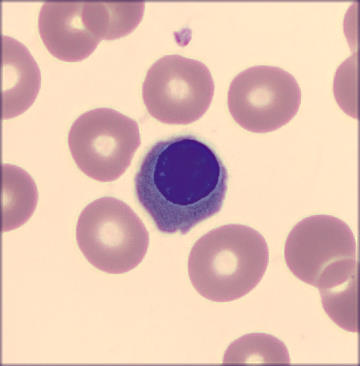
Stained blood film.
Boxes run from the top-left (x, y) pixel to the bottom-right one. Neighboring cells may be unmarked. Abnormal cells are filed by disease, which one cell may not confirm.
(134, 132) to (228, 234): erythroblast